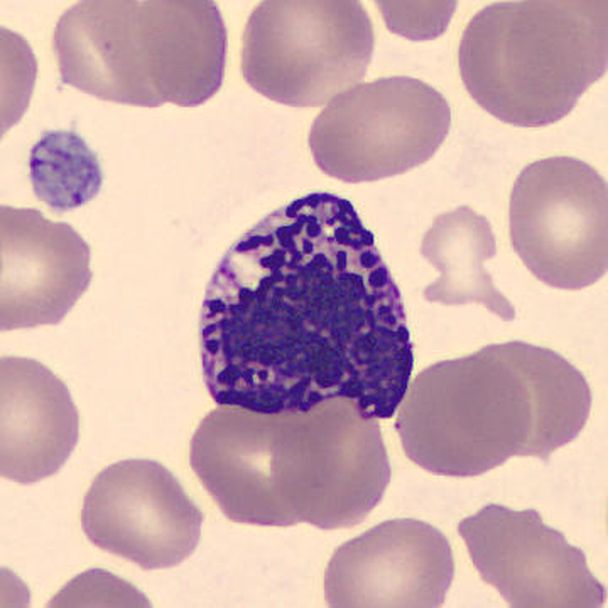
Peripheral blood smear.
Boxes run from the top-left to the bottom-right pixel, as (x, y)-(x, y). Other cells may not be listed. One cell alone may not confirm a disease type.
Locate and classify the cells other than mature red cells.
Basophil: (195, 190)-(417, 426)